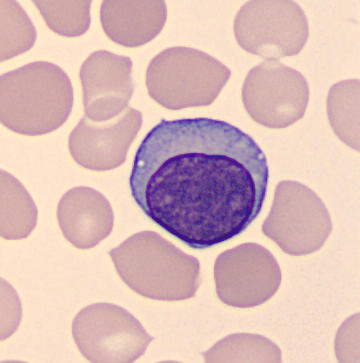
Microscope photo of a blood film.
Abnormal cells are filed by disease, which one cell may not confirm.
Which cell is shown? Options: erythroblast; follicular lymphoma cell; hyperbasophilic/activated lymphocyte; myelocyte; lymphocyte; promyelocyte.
Hyperbasophilic/activated lymphocyte.